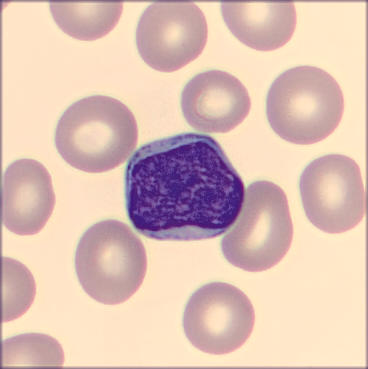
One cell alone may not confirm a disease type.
Peripheral blood smear.
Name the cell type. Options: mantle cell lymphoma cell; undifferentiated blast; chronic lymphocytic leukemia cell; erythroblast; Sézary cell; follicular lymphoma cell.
The cell is a chronic lymphocytic leukemia cell.